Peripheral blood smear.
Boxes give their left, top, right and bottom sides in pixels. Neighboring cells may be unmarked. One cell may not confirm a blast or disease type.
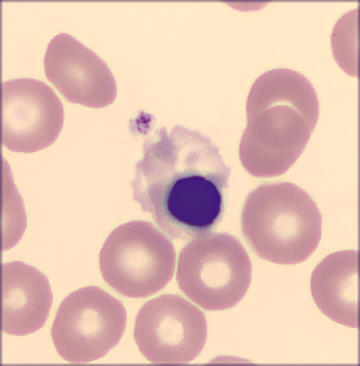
Erythroblast: left=132, top=125, right=228, bottom=240